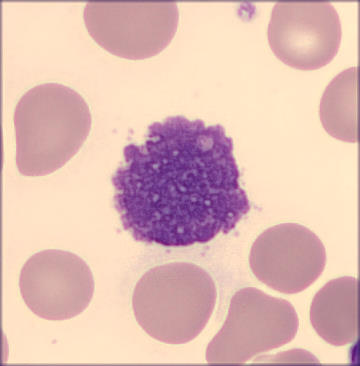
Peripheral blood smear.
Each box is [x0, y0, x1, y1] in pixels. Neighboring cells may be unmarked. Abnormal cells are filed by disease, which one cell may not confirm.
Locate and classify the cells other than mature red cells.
Lysed cell: [110, 115, 249, 253]